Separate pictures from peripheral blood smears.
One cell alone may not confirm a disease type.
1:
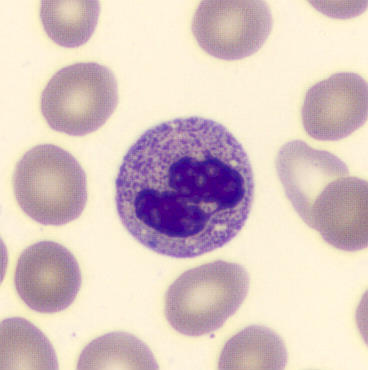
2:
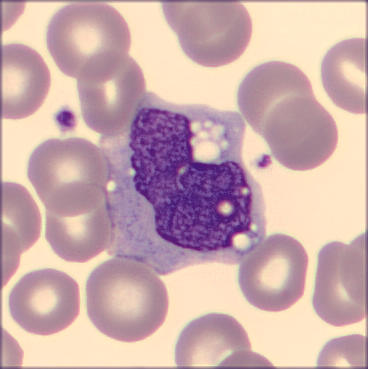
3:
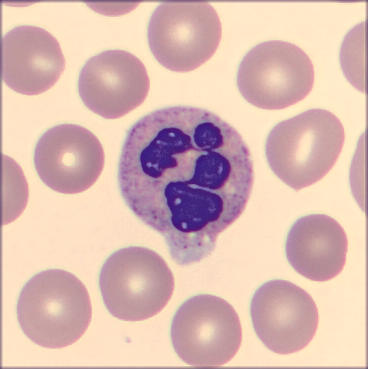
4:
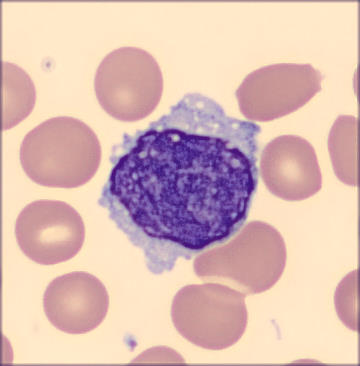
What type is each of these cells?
1: neutrophil
2: monocyte
3: neutrophil
4: marginal zone lymphoma cell